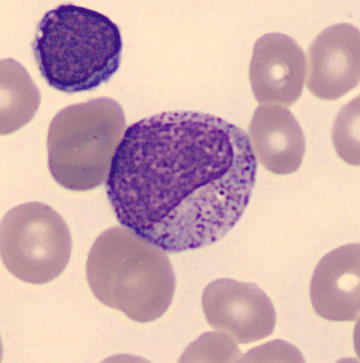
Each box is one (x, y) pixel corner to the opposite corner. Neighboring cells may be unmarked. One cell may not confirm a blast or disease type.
Peripheral blood smear.
Lymphocyte: (11, 0) to (148, 104)
Myelocyte: (104, 104) to (258, 253)